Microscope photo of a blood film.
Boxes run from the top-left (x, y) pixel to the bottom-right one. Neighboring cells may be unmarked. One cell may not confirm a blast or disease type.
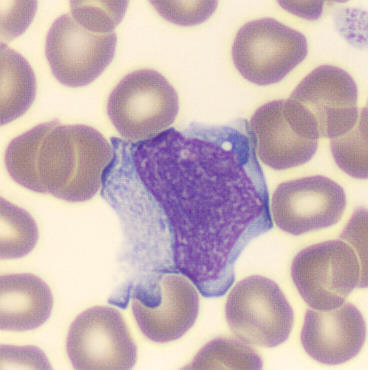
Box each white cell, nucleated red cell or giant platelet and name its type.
Hyperbasophilic/activated lymphocyte: (99, 119) to (271, 298)